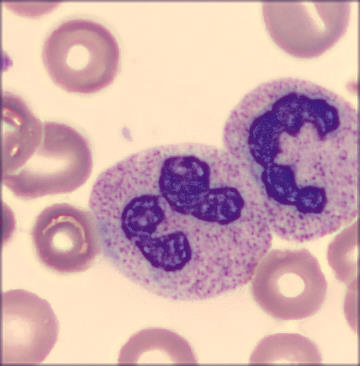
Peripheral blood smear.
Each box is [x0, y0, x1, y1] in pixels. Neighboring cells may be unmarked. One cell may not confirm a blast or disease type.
Neutrophil: [85, 138, 274, 304]
Neutrophil: [221, 74, 358, 246]